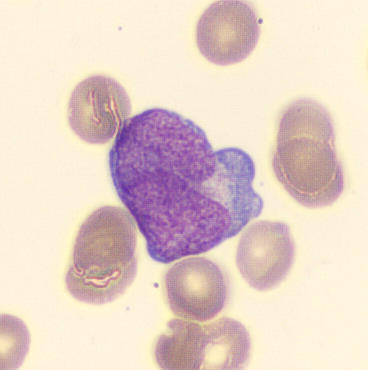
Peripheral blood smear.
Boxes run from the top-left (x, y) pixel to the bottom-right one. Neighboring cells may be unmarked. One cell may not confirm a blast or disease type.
Acute promyelocytic leukemia (AML-M3) cell: (105, 106) to (263, 267)